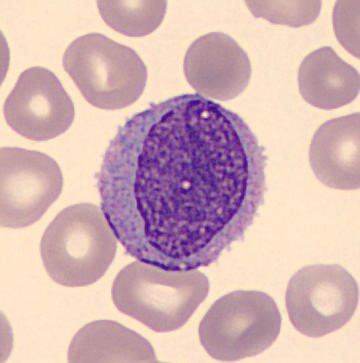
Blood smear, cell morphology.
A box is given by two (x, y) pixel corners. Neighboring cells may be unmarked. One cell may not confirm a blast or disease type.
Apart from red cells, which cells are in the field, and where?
Monoblast: (96, 92)-(265, 274)